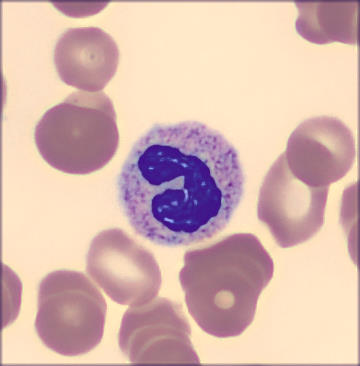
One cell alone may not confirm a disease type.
Microscope photo of a blood film.
This is a neutrophil.